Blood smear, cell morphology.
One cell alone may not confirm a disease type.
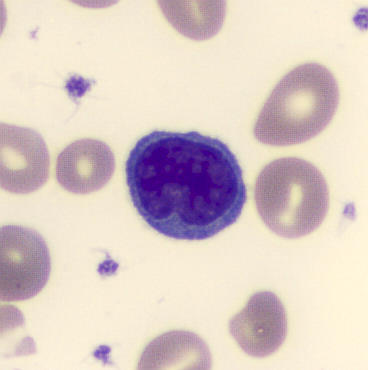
Classified as a lymphocyte.